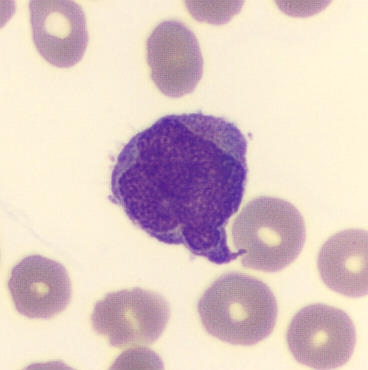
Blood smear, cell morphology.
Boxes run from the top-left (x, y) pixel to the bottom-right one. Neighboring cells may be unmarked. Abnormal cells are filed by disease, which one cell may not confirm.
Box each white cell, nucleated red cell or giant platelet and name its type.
Acute promyelocytic leukemia (AML-M3) cell: (107, 109) to (250, 265)